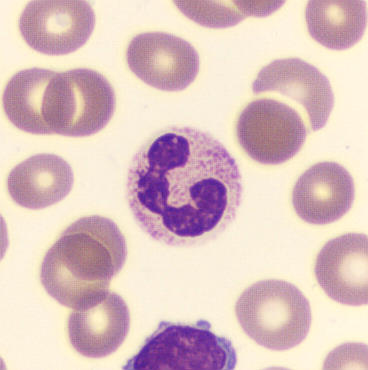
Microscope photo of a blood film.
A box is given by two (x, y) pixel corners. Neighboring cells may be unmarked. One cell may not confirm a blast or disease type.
(124, 123)-(244, 250): neutrophil